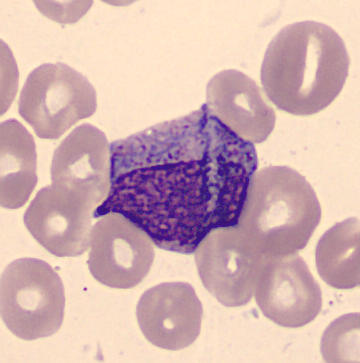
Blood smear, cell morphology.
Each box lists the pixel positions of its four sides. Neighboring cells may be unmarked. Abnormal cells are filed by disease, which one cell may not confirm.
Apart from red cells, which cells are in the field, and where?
Myelocyte: left=97, top=103, right=259, bottom=253